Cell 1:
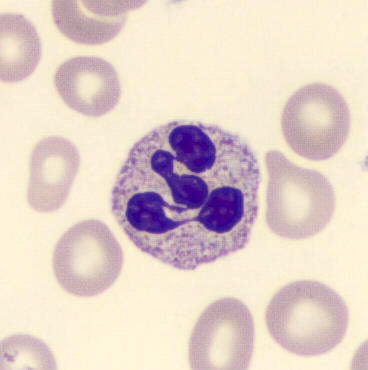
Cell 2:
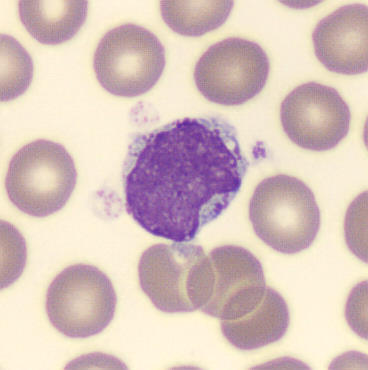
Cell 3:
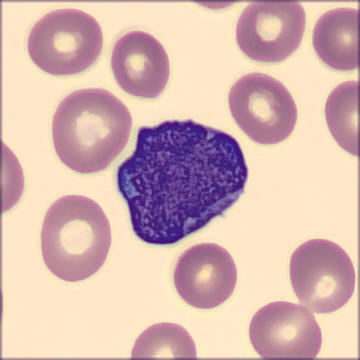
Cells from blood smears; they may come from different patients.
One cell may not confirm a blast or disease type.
Cell 1: neutrophil
Cell 2: large granular lymphocyte
Cell 3: acute promyelocytic leukemia (AML-M3) cell